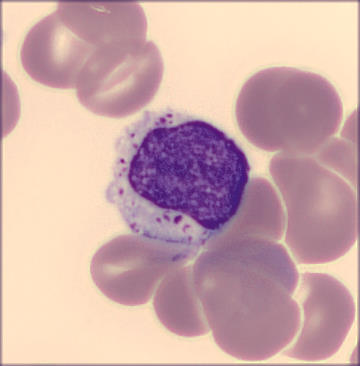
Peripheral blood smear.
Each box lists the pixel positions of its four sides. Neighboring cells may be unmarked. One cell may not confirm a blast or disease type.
Large granular lymphocyte: left=104, top=106, right=250, bottom=252